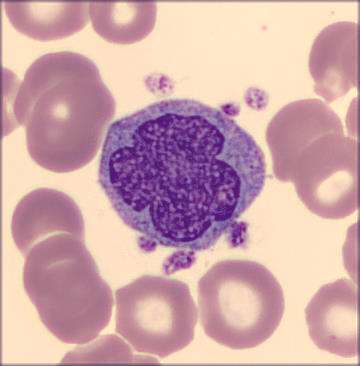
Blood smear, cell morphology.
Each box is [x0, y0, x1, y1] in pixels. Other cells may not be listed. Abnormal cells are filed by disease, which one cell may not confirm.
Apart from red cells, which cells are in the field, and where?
Monocyte: [97, 97, 266, 252]